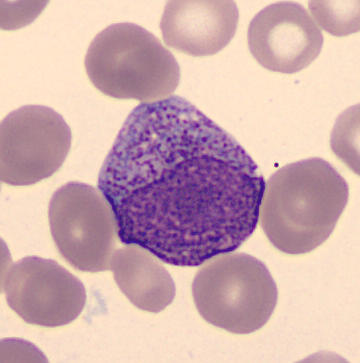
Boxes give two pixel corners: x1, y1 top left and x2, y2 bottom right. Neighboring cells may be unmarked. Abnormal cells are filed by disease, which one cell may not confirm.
Microscope photo of a blood film.
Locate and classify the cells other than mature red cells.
Promyelocyte: x1=95 y1=96 x2=265 y2=268